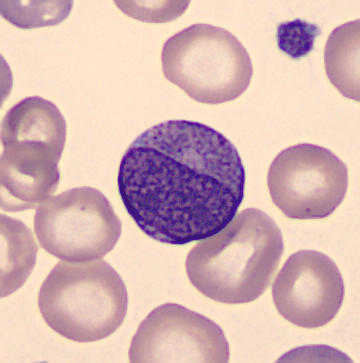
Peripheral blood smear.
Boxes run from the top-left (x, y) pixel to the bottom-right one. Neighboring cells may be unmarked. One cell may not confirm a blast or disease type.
Hyperbasophilic/activated lymphocyte: (115, 117) to (247, 247)